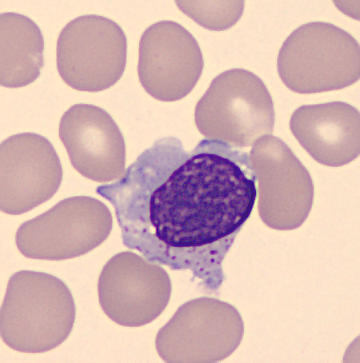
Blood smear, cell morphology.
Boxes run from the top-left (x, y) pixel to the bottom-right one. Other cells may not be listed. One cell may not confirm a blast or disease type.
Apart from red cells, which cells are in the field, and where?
Large granular lymphocyte: (99, 135) to (259, 274)